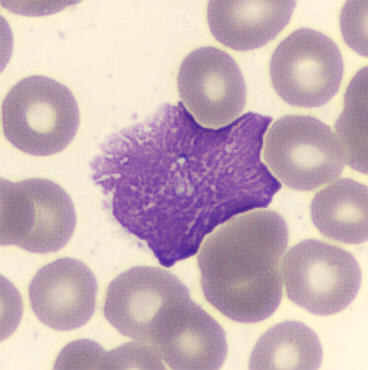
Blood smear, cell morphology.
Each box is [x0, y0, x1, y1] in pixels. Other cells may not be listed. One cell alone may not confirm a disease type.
[89, 100, 281, 267]: lysed cell